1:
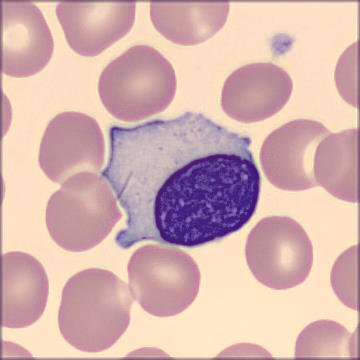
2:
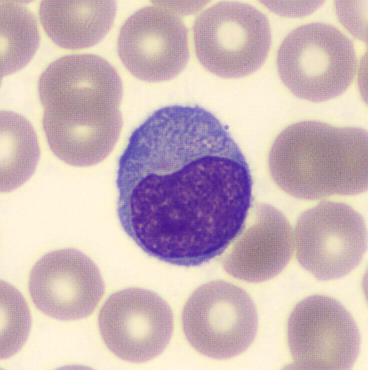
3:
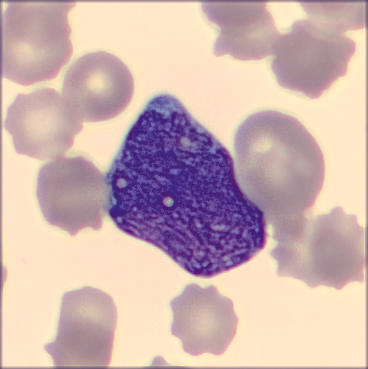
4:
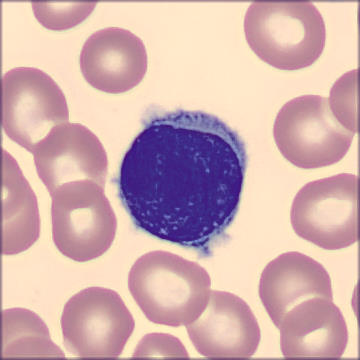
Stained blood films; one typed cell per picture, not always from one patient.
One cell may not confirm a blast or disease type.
1: large granular lymphocyte
2: hyperbasophilic/activated lymphocyte
3: lymphoblast
4: Sézary cell